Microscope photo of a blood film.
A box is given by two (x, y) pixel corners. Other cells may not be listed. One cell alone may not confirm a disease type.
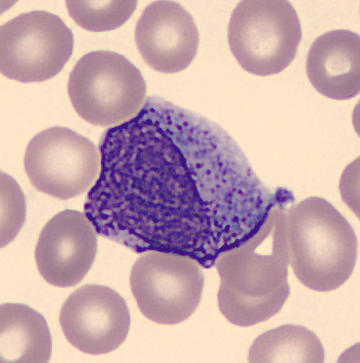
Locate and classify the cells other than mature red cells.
Promyelocyte: (82, 94)-(268, 272)